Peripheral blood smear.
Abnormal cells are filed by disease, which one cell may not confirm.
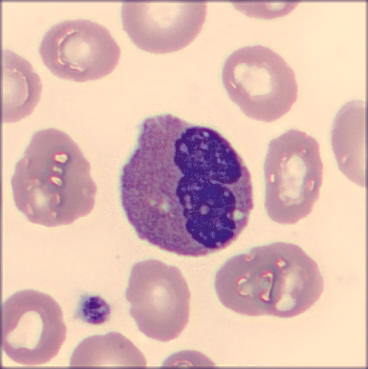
Classified as an eosinophil.